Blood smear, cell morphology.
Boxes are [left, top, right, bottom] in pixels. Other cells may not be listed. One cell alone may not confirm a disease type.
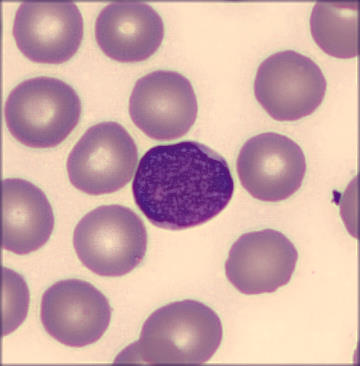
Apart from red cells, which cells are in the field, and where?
Follicular lymphoma cell: [130, 138, 234, 230]